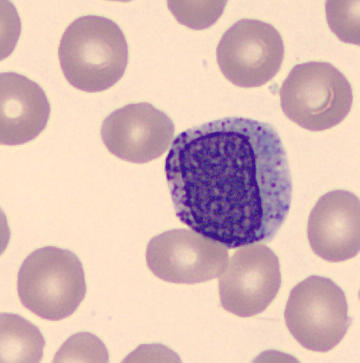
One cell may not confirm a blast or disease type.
Stained blood film.
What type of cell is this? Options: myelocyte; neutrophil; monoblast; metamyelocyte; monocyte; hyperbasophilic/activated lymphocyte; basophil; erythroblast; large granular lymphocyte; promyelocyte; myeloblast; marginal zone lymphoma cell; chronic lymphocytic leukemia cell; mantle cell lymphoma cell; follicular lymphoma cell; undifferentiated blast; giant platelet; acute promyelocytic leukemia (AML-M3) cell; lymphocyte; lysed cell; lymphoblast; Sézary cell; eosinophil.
Myelocyte.